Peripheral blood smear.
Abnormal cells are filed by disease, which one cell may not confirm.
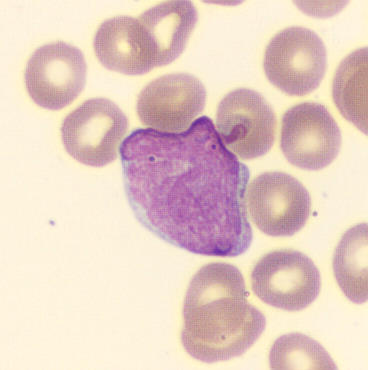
Acute promyelocytic leukemia (AML-M3) cell.